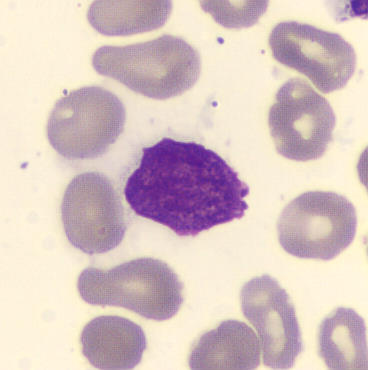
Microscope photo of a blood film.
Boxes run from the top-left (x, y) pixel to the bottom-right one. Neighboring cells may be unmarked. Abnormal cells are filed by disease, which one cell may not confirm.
Lysed cell: (123, 135) to (250, 239)